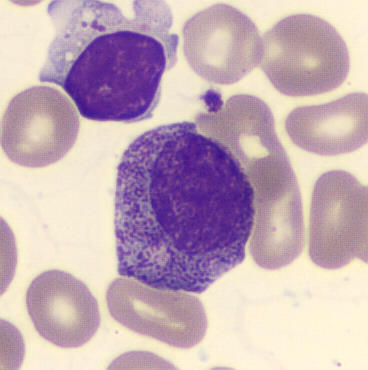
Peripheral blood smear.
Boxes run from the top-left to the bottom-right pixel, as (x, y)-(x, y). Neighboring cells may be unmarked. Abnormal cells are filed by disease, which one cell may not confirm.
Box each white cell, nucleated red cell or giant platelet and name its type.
Lymphocyte: (39, 0)-(179, 125)
Promyelocyte: (107, 122)-(255, 296)